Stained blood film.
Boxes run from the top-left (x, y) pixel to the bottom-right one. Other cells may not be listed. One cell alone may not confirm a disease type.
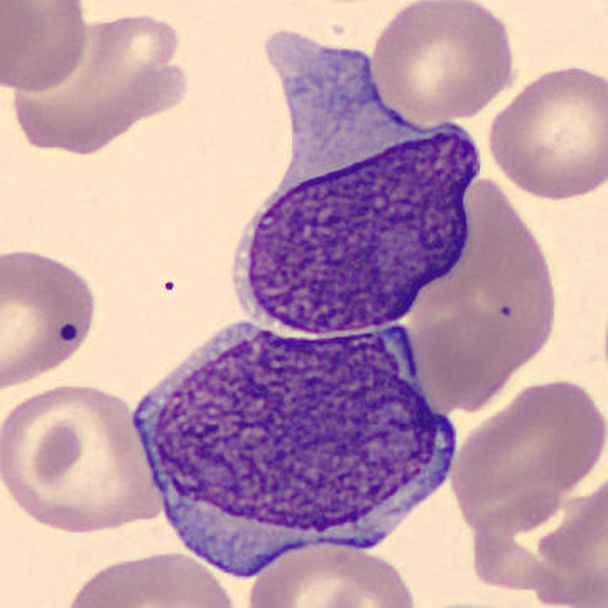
Myeloblast: (132, 311) to (456, 580)
Myeloblast: (230, 45) to (481, 343)